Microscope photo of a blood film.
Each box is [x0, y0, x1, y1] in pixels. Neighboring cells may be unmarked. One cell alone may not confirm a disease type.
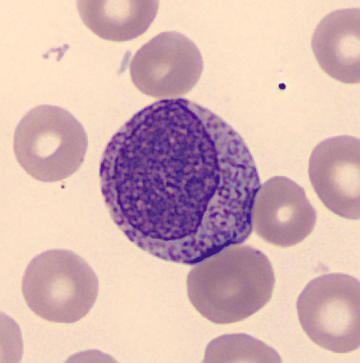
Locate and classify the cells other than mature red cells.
Myelocyte: [96, 97, 260, 267]